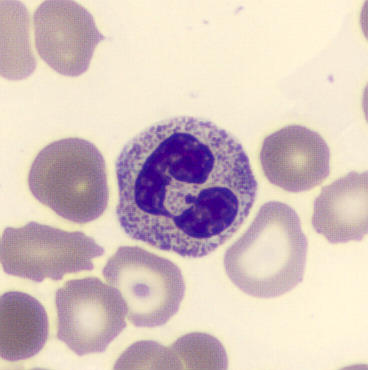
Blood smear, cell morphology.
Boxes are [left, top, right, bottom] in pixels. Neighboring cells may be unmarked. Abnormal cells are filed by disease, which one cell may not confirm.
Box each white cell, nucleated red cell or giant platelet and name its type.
Neutrophil: [112, 113, 258, 261]